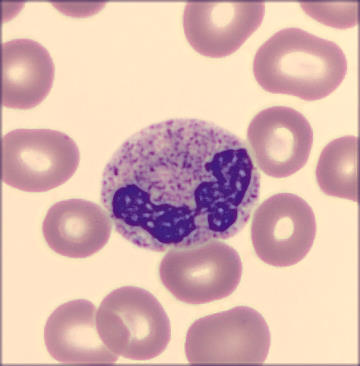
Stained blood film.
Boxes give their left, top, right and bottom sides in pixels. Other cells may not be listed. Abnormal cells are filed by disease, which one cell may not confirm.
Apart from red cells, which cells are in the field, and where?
Neutrophil: left=99, top=116, right=260, bottom=256